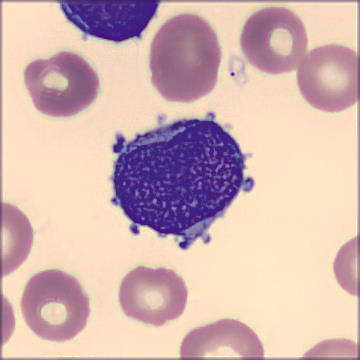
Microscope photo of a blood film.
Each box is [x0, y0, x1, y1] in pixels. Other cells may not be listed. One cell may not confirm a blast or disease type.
[108, 115, 248, 250]: undifferentiated blast